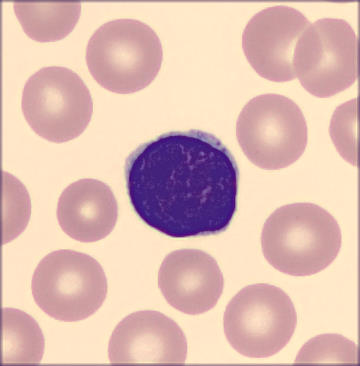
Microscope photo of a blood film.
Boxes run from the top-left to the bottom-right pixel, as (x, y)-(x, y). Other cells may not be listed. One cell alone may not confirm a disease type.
Lymphocyte: (124, 126)-(239, 238)